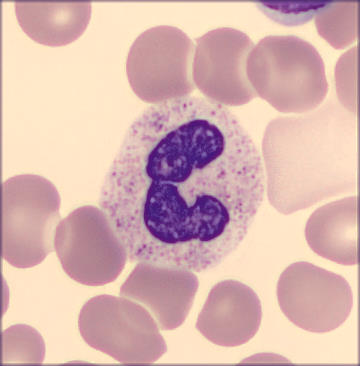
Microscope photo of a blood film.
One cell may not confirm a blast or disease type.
Neutrophil.